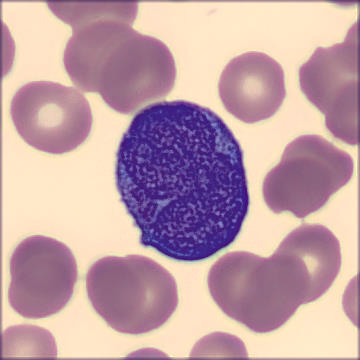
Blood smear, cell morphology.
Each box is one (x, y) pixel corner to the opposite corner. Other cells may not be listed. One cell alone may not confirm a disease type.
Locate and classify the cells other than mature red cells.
Acute promyelocytic leukemia (AML-M3) cell: (113, 100) to (252, 261)